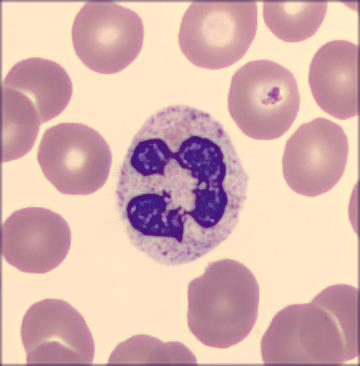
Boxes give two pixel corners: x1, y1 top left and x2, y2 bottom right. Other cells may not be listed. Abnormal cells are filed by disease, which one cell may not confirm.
Peripheral blood smear.
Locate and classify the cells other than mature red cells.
Neutrophil: x1=114 y1=105 x2=250 y2=267